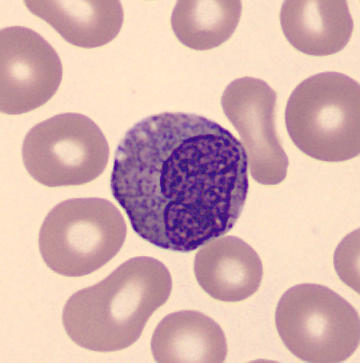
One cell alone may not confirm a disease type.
Blood smear, cell morphology.
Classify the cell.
Metamyelocyte.